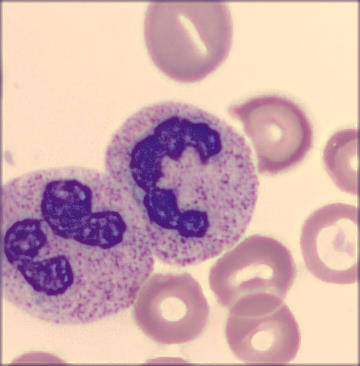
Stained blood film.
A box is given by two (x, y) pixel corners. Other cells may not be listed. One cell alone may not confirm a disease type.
(0, 163)-(155, 327): neutrophil
(104, 100)-(258, 267): neutrophil